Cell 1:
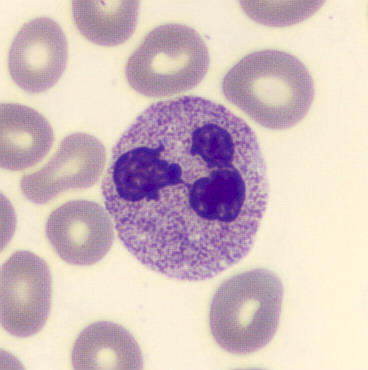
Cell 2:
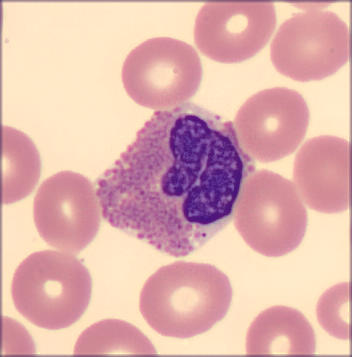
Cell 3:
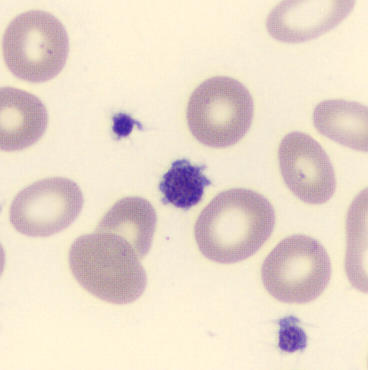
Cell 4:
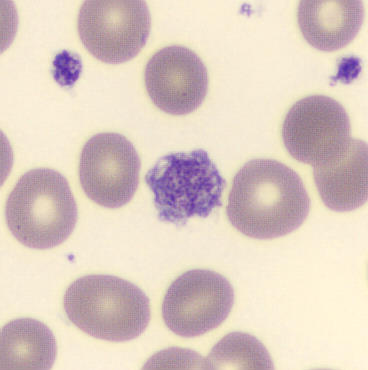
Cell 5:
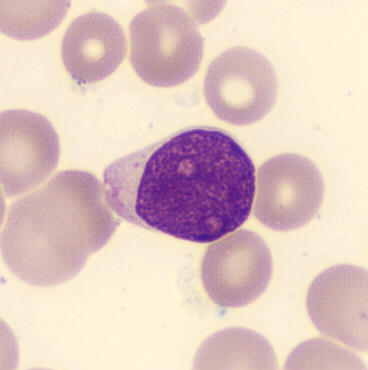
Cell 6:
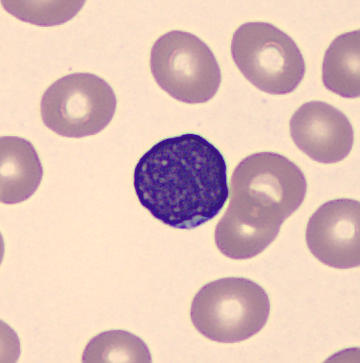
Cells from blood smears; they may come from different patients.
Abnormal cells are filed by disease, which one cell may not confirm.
Cell 1: neutrophil
Cell 2: eosinophil
Cell 3: giant platelet
Cell 4: giant platelet
Cell 5: myeloblast
Cell 6: lymphoblast